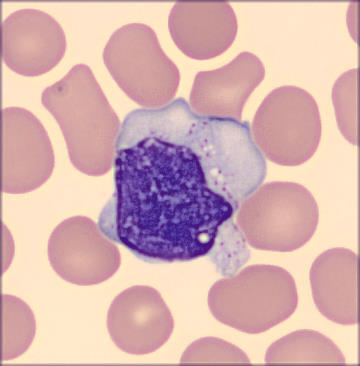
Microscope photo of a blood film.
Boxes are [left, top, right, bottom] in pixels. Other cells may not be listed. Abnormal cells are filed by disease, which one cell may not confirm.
Marginal zone lymphoma cell: [106, 97, 262, 276]